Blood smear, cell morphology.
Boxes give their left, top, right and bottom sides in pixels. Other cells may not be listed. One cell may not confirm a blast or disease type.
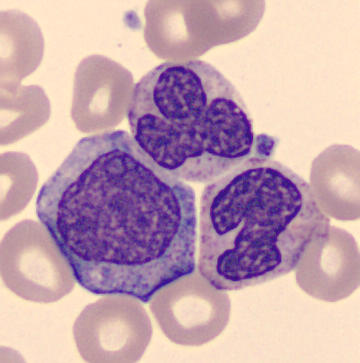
left=37, top=131, right=194, bottom=301: hyperbasophilic/activated lymphocyte